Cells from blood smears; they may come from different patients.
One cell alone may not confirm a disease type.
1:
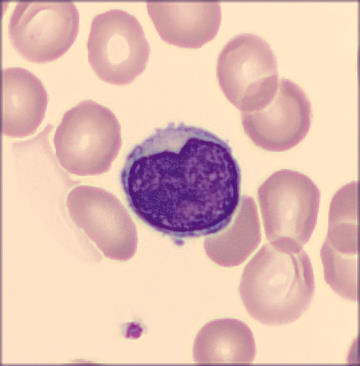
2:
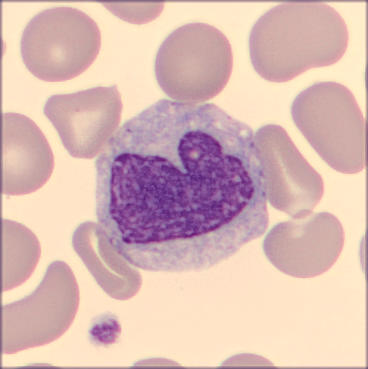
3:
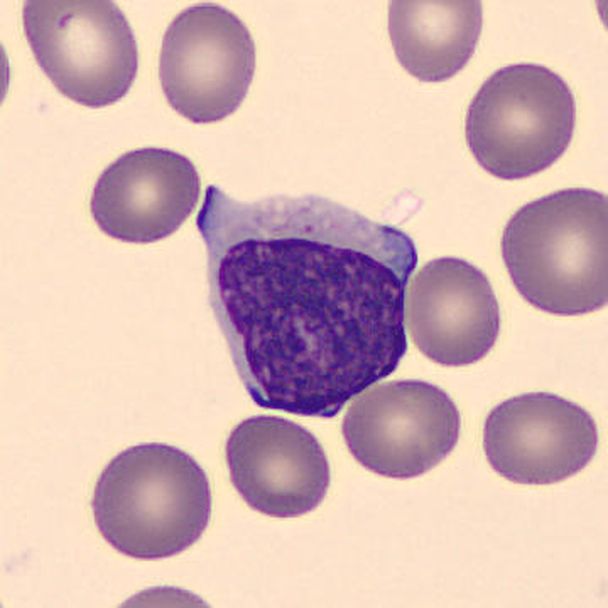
1: lymphocyte
2: monocyte
3: marginal zone lymphoma cell